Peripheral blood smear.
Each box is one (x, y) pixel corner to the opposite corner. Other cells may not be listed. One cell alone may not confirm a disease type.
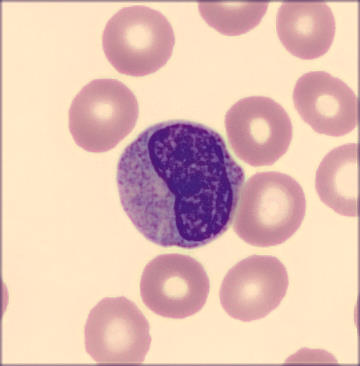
(114, 118) to (245, 250): metamyelocyte